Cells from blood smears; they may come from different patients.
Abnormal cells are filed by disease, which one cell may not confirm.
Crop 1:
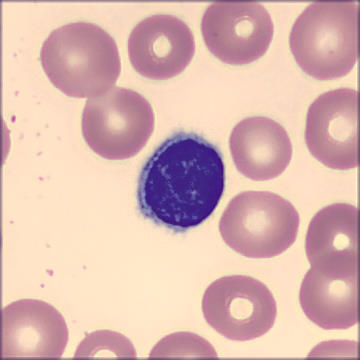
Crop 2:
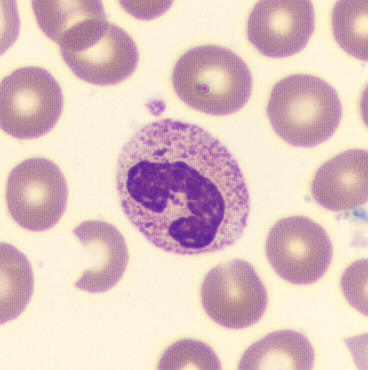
Crop 1: chronic lymphocytic leukemia cell
Crop 2: neutrophil